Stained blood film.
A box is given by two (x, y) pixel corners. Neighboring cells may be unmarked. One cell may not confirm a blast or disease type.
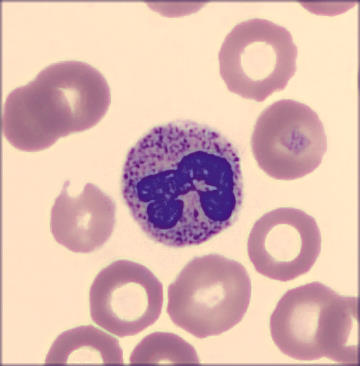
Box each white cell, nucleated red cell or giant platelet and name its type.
Neutrophil: (120, 118)-(245, 249)